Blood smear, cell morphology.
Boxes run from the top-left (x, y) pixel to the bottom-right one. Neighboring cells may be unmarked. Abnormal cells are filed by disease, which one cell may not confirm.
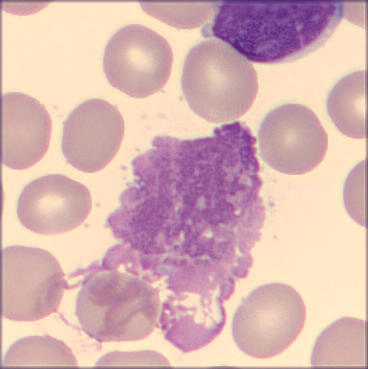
Lysed cell: (114, 119) to (264, 327)